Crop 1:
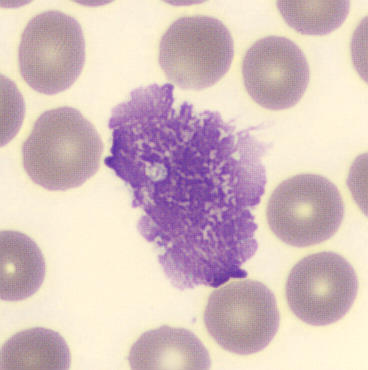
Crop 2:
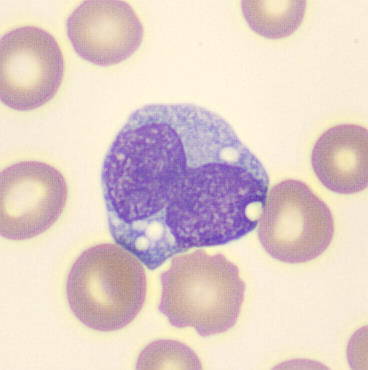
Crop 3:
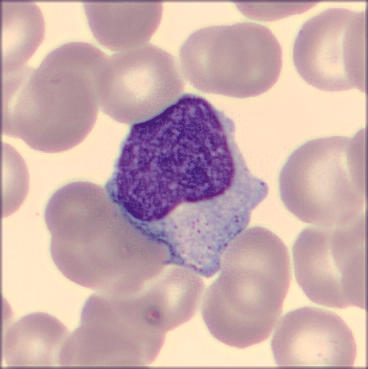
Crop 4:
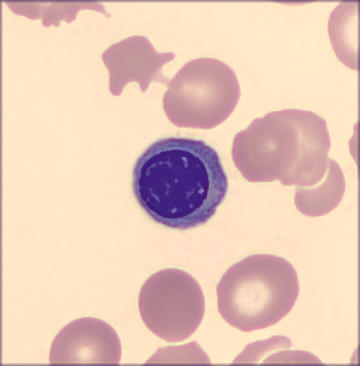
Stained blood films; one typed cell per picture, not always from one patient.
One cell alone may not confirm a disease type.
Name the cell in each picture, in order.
Crop 1: lysed cell
Crop 2: monocyte
Crop 3: large granular lymphocyte
Crop 4: erythroblast